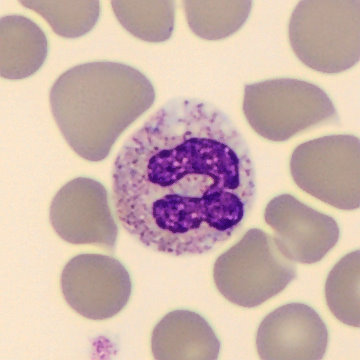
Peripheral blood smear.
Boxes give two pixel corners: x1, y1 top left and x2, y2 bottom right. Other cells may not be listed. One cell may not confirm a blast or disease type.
Neutrophil: x1=109 y1=98 x2=259 y2=259